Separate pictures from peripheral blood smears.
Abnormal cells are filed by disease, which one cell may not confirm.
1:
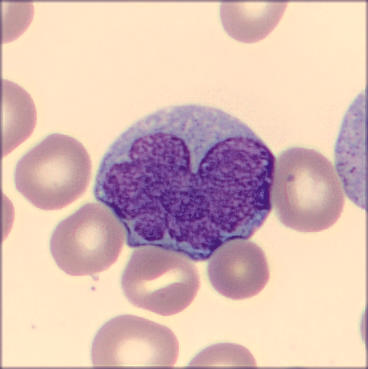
Monoblast.
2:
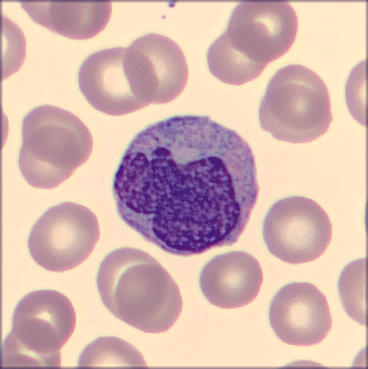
Monocyte.
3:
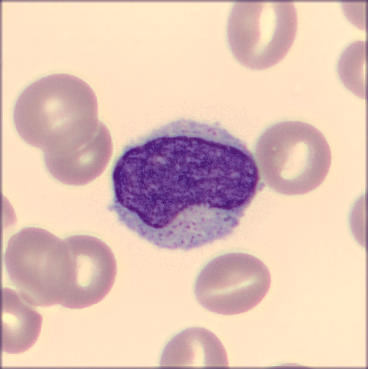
Large granular lymphocyte.